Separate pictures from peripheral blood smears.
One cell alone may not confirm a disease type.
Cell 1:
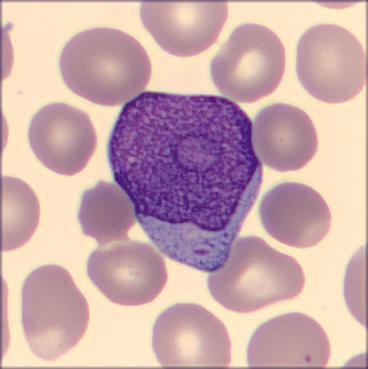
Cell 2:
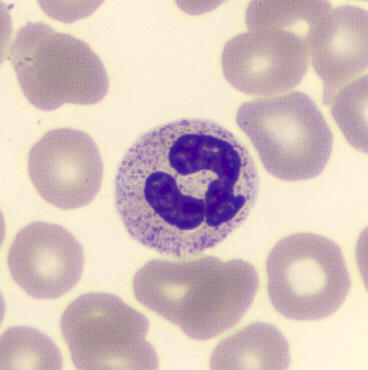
Cell 1: myeloblast
Cell 2: neutrophil